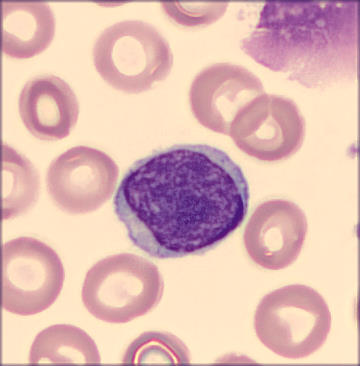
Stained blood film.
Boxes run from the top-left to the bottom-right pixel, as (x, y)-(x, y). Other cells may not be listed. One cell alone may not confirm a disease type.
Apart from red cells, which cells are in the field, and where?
Chronic lymphocytic leukemia cell: (114, 140)-(251, 261)